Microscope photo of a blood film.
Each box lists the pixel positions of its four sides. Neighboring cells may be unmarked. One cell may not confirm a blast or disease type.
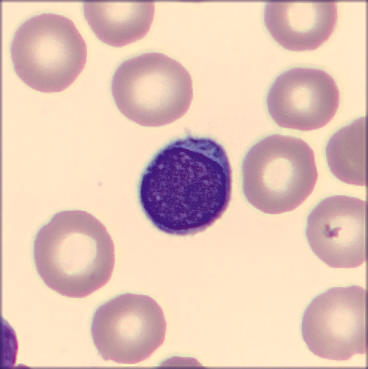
left=0, top=307, right=20, bottom=366: chronic lymphocytic leukemia cell
left=135, top=134, right=233, bottom=236: chronic lymphocytic leukemia cell